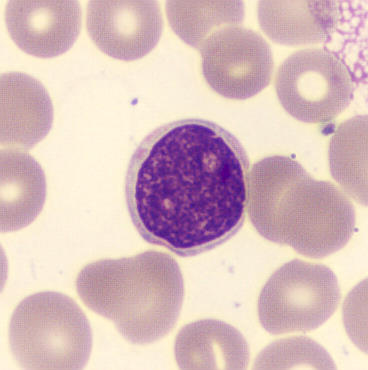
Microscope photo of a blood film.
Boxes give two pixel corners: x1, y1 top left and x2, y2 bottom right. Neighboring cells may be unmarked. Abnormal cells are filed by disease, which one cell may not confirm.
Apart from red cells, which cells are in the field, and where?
Myeloblast: x1=124 y1=117 x2=251 y2=259